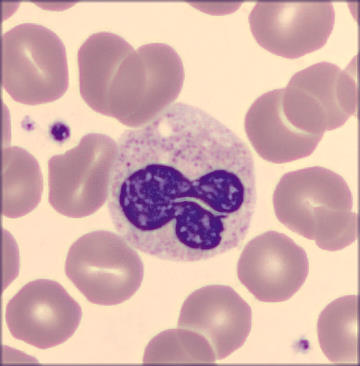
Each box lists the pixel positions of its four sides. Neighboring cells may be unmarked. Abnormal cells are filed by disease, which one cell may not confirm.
Peripheral blood smear.
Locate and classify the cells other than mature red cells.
Neutrophil: left=108, top=103, right=257, bottom=264